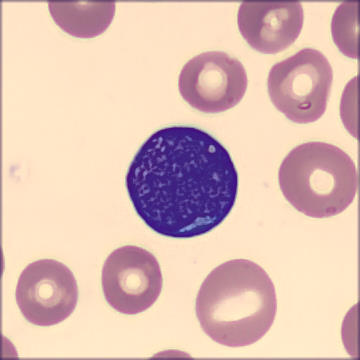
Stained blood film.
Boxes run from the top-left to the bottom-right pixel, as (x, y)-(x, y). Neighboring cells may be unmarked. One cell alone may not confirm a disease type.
Lymphoblast: (125, 122)-(239, 240)